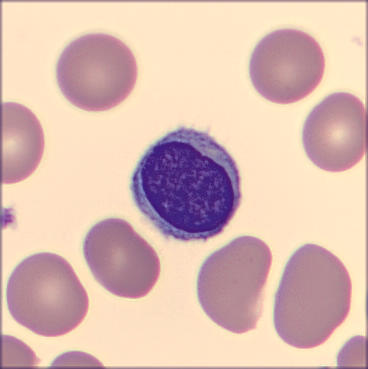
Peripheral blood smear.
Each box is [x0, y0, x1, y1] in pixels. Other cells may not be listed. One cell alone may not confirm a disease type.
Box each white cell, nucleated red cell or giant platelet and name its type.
Lymphocyte: [129, 125, 242, 242]